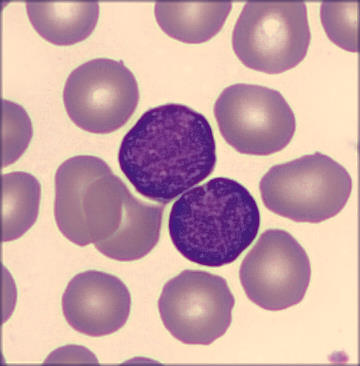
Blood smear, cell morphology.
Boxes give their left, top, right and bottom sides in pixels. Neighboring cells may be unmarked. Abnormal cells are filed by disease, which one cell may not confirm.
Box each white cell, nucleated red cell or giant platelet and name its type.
Follicular lymphoma cell: left=119, top=102, right=215, bottom=202
Follicular lymphoma cell: left=162, top=172, right=257, bottom=260